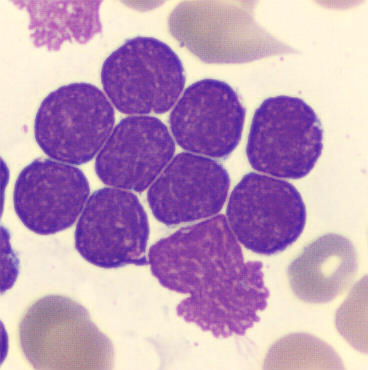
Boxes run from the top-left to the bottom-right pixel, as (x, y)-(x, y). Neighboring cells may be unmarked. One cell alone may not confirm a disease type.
Stained blood film.
Follicular lymphoma cell: (13, 149)-(81, 248)
Follicular lymphoma cell: (18, 69)-(112, 149)
Follicular lymphoma cell: (61, 176)-(163, 263)
Follicular lymphoma cell: (93, 26)-(180, 108)
Lysed cell: (154, 224)-(251, 325)
Follicular lymphoma cell: (170, 50)-(243, 157)
Follicular lymphoma cell: (216, 169)-(310, 261)
Follicular lymphoma cell: (244, 94)-(326, 179)
8 cells are marked: follicular lymphoma cell (7) and lysed cell (1).